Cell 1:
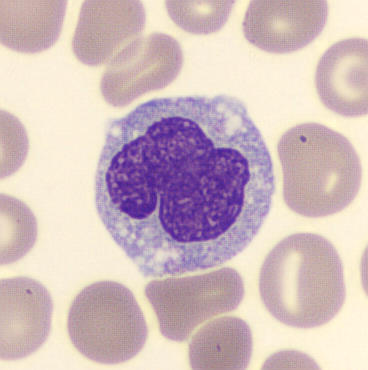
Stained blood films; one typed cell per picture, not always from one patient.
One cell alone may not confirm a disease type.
Monocyte.
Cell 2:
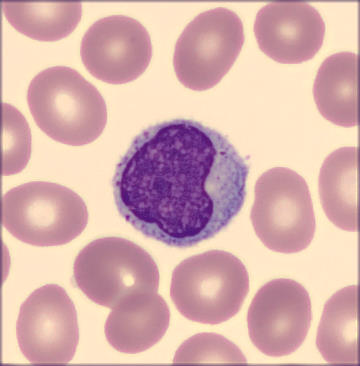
Large granular lymphocyte.